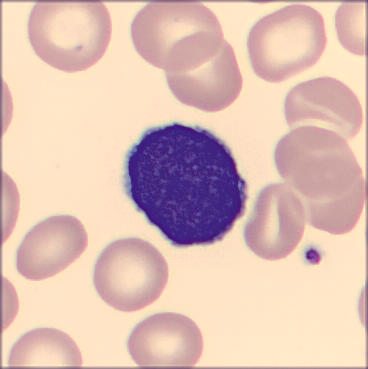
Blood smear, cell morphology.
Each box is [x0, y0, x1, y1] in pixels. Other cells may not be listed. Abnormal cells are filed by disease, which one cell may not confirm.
Sézary cell: [121, 120, 249, 247]